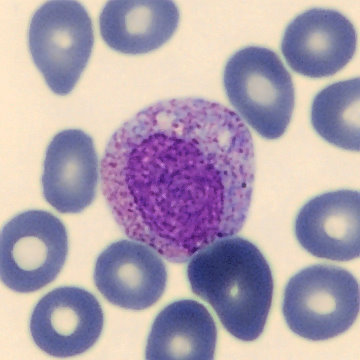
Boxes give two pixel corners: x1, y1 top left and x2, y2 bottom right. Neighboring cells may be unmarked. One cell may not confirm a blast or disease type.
Blood smear, cell morphology.
x1=97 y1=95 x2=258 y2=264: myelocyte